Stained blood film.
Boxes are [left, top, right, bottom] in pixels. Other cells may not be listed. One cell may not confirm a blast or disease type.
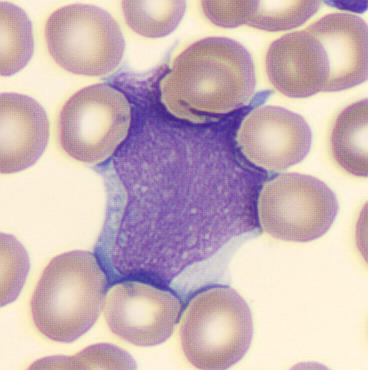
Mantle cell lymphoma cell: [89, 70, 268, 306]